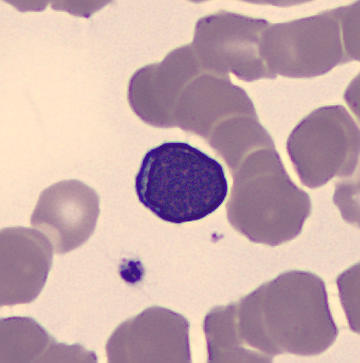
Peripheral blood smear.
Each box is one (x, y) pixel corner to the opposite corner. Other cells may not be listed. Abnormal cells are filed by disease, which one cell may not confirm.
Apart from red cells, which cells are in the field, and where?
Sézary cell: (132, 138) to (227, 226)